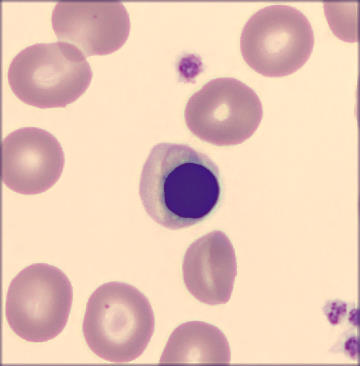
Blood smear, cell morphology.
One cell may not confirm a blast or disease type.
Erythroblast.